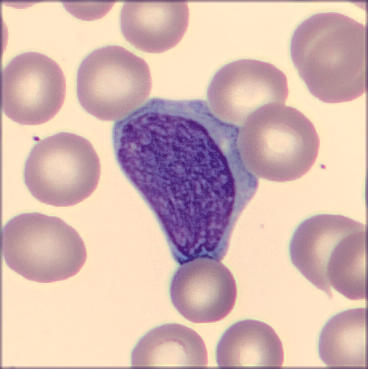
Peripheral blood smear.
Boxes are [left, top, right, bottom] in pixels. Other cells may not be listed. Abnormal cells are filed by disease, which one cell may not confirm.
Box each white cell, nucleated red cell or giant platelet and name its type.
Myeloblast: [109, 95, 257, 266]